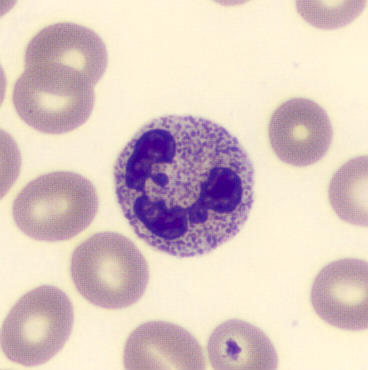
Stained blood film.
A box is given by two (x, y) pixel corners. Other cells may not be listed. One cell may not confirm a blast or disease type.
Neutrophil: (111, 108)-(259, 259)